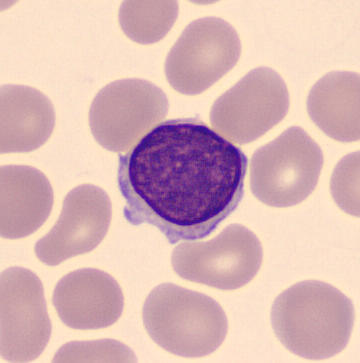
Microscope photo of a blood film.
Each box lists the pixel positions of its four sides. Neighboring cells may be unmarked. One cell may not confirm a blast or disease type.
Marginal zone lymphoma cell: left=117, top=116, right=248, bottom=243